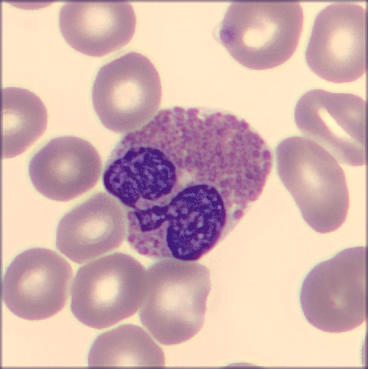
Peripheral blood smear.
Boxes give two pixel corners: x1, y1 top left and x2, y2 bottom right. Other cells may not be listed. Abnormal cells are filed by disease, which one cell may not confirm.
Eosinophil: x1=101 y1=103 x2=272 y2=262